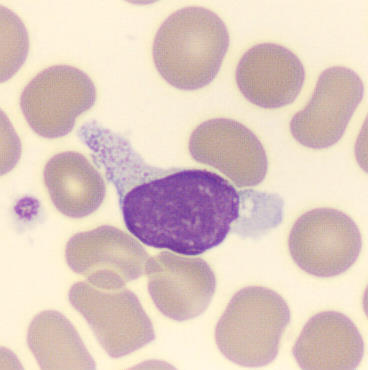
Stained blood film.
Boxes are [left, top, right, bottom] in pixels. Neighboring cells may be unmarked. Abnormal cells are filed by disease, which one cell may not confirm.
[120, 163, 241, 258]: large granular lymphocyte